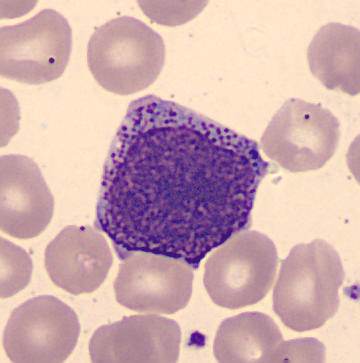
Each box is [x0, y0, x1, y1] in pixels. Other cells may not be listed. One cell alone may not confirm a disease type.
Peripheral blood smear.
[91, 95, 268, 271]: promyelocyte